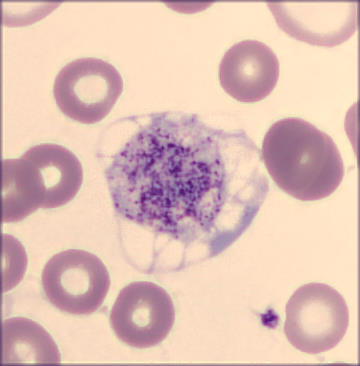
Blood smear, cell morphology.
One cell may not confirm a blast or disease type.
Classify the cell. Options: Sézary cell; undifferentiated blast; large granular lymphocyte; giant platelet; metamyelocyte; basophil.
This is a giant platelet.